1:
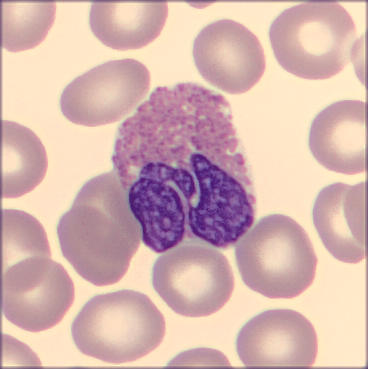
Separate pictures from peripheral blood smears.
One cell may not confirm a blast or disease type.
Eosinophil.
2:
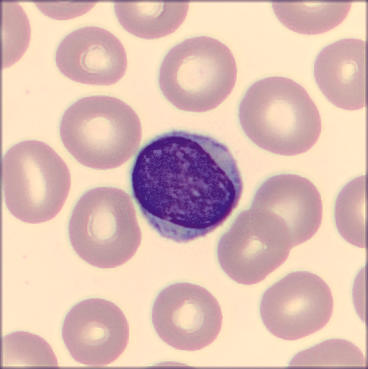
Chronic lymphocytic leukemia cell.
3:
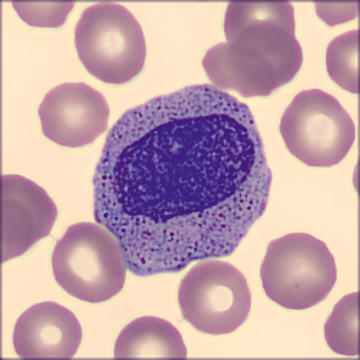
Acute promyelocytic leukemia (AML-M3) cell.
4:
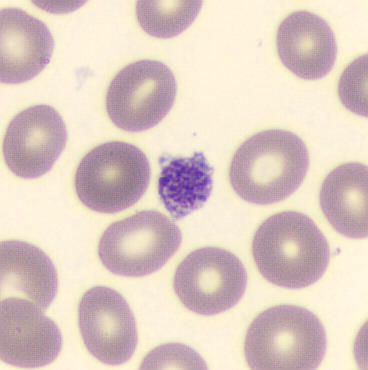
Giant platelet.